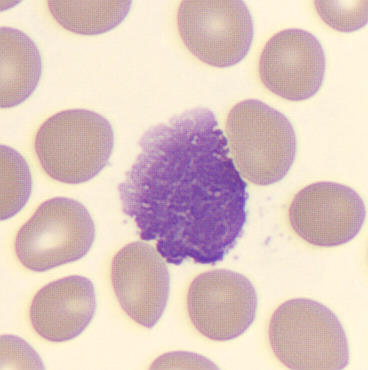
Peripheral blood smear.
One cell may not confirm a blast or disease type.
This is a lysed cell.